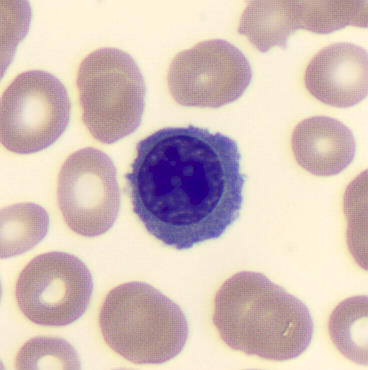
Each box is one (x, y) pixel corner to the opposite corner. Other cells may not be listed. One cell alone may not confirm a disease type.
Stained blood film.
(125, 122) to (249, 251): erythroblast